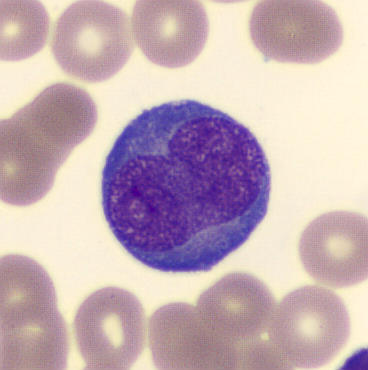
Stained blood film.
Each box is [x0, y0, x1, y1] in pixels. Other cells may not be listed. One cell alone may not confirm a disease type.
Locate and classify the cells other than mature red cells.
Monoblast: [96, 97, 275, 276]
Monoblast: [324, 341, 368, 370]